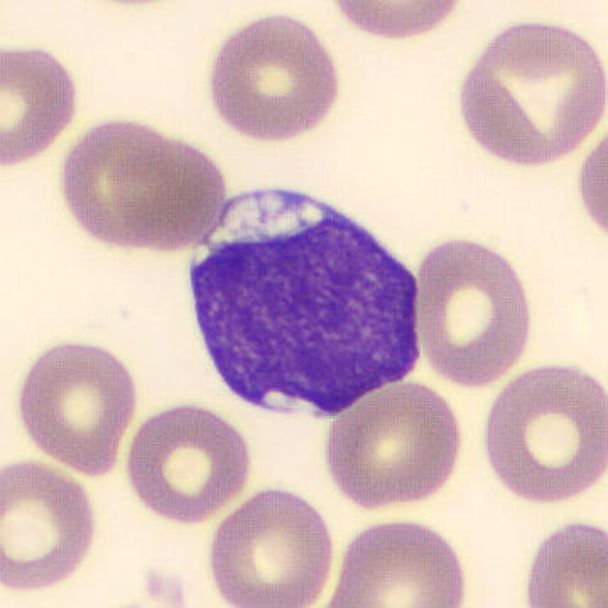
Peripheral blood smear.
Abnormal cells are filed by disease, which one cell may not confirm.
This is an undifferentiated blast.